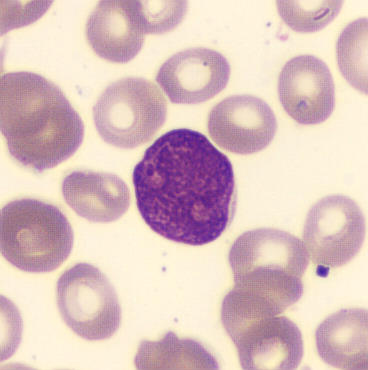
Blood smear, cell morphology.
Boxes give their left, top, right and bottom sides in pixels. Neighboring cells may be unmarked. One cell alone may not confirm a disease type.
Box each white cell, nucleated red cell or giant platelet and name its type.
Lymphoblast: left=130, top=125, right=240, bottom=249